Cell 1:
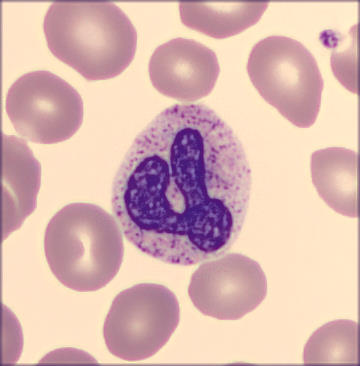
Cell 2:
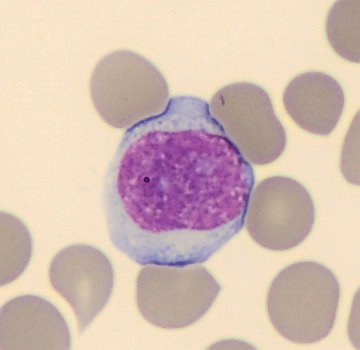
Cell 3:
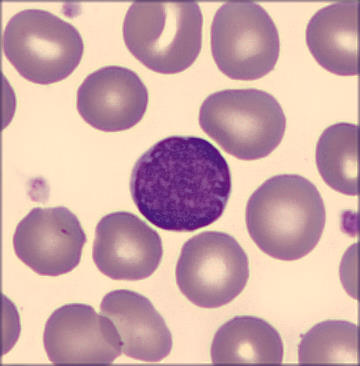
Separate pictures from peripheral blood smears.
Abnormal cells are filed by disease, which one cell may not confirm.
Cell 1: neutrophil
Cell 2: hyperbasophilic/activated lymphocyte
Cell 3: follicular lymphoma cell